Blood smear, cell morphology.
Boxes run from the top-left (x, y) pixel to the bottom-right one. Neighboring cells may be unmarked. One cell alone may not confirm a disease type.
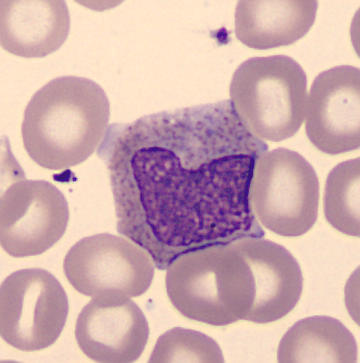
Metamyelocyte: (105, 100) to (268, 271)